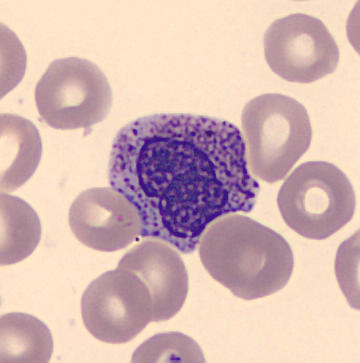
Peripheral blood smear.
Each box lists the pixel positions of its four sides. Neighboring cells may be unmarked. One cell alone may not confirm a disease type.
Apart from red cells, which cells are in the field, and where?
Metamyelocyte: left=106, top=108, right=258, bottom=253